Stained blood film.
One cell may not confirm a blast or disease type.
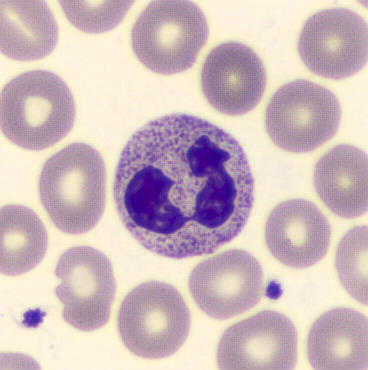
The cell is a neutrophil.